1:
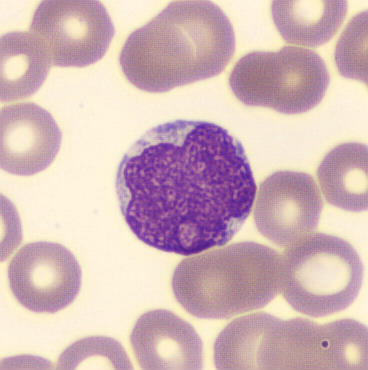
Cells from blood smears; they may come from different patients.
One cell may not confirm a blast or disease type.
Monoblast.
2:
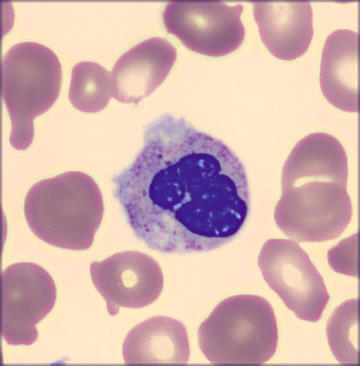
Neutrophil.
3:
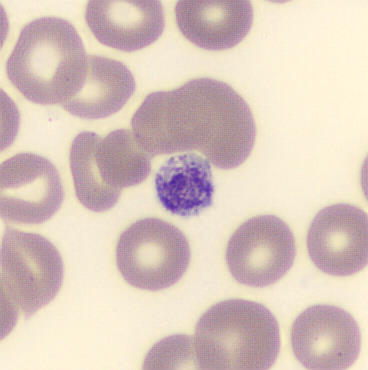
Giant platelet.